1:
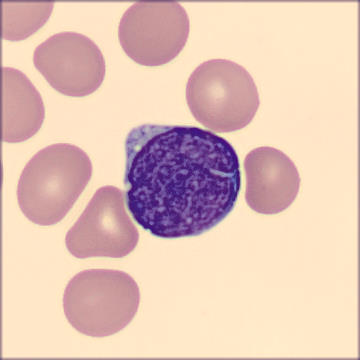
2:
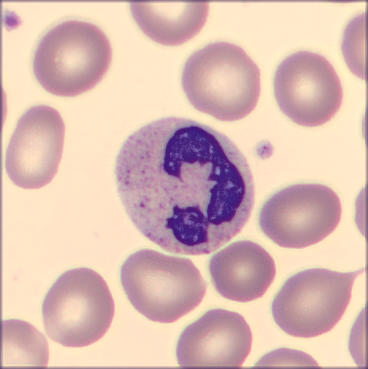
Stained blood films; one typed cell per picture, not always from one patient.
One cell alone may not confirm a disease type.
1: undifferentiated blast
2: neutrophil